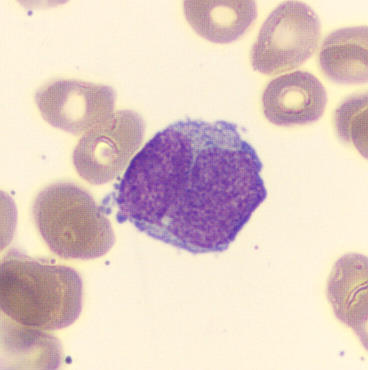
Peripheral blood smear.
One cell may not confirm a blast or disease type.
Acute promyelocytic leukemia (AML-M3) cell.